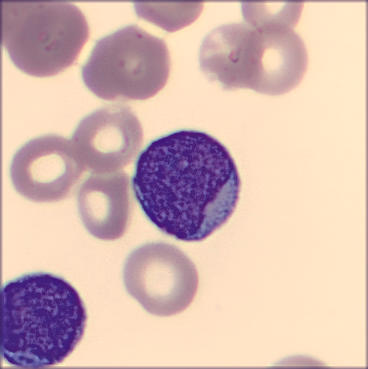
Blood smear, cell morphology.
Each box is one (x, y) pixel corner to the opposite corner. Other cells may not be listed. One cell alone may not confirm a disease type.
Undifferentiated blast: (130, 125) to (242, 242)